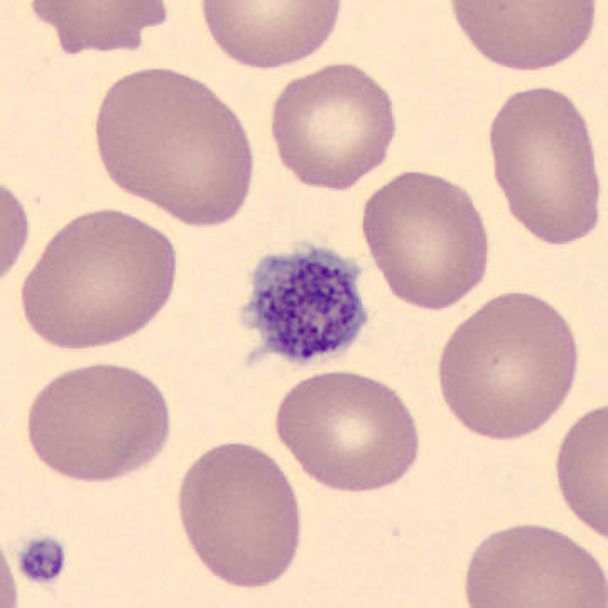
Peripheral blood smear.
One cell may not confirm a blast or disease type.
Classified as a giant platelet.